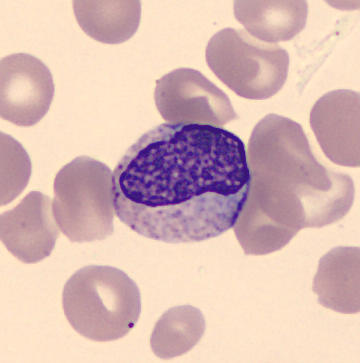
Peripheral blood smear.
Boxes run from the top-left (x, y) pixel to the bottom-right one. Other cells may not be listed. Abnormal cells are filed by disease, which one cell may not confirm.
Metamyelocyte: (109, 120) to (251, 246)